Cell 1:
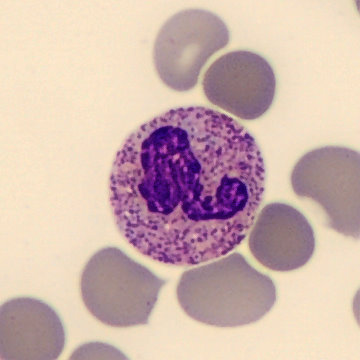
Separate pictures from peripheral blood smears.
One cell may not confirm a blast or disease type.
Neutrophil.
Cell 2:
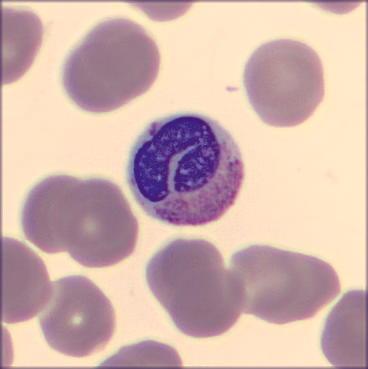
Eosinophil.
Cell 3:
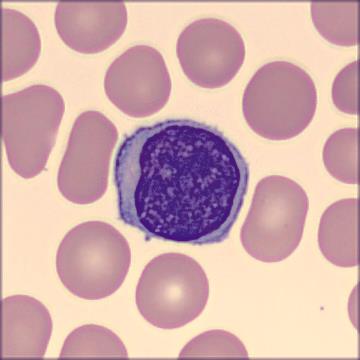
Chronic lymphocytic leukemia cell.